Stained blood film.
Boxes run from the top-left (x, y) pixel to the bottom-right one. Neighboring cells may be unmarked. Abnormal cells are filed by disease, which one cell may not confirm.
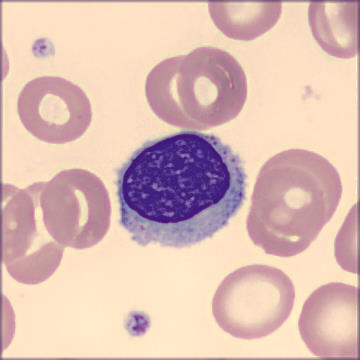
(114, 129) to (248, 251): large granular lymphocyte